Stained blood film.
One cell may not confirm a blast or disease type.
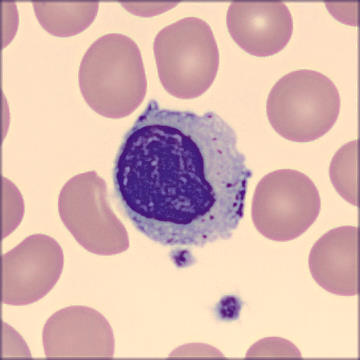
Cell type: large granular lymphocyte.